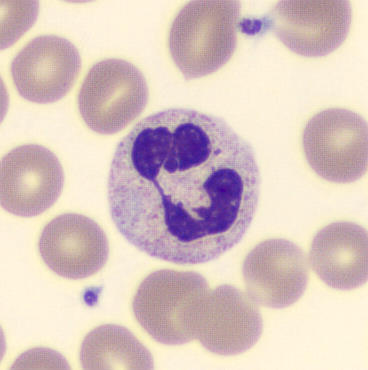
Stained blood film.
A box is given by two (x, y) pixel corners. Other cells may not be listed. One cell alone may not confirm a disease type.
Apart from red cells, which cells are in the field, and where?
Neutrophil: (104, 106)-(261, 266)